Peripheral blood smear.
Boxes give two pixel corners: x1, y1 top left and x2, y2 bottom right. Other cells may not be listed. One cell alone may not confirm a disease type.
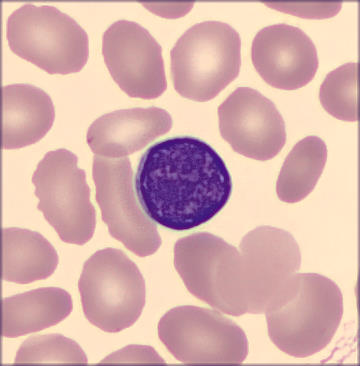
Lymphoblast: x1=133 y1=133 x2=232 y2=231